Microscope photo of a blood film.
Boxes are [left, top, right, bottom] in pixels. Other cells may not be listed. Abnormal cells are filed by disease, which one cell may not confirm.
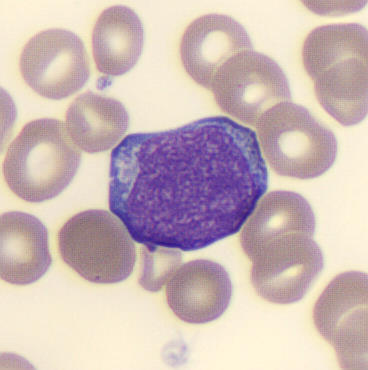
Undifferentiated blast: [106, 112, 269, 253]